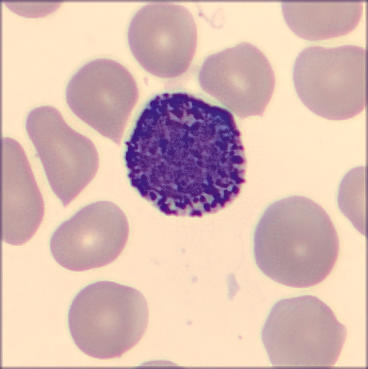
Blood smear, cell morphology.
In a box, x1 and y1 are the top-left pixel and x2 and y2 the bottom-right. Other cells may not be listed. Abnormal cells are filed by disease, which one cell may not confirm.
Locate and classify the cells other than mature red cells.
Basophil: x1=122 y1=89 x2=248 y2=219